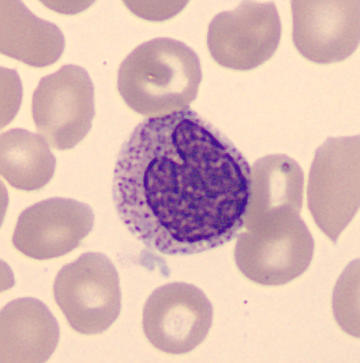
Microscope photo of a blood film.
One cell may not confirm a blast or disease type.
Metamyelocyte.